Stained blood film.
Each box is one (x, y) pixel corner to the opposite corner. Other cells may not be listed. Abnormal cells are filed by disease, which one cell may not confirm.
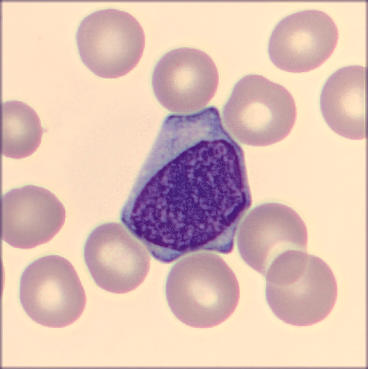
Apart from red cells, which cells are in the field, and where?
Chronic lymphocytic leukemia cell: (119, 106) to (254, 264)